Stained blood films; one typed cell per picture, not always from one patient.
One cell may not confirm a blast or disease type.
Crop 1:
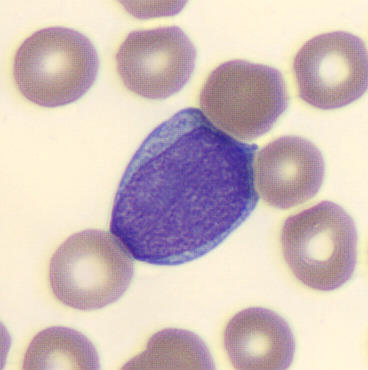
Myeloblast.
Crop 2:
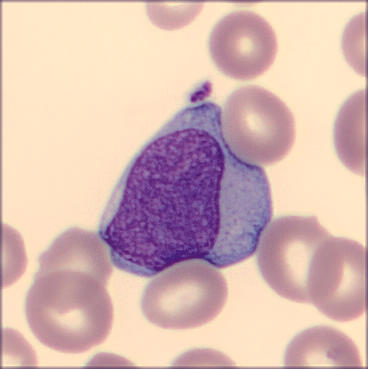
Myeloblast.